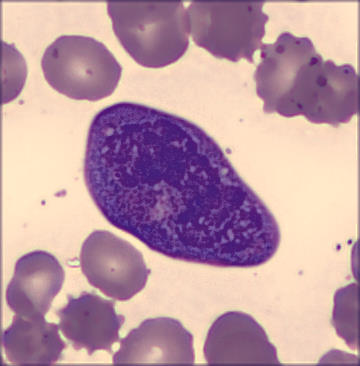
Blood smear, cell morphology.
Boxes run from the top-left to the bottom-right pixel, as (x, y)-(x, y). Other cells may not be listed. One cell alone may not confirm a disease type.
(78, 99)-(282, 270): acute promyelocytic leukemia (AML-M3) cell